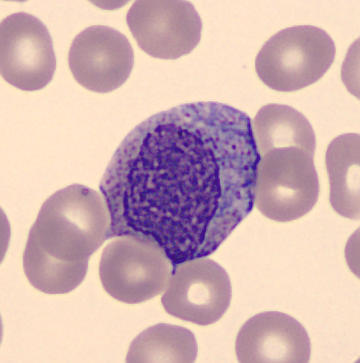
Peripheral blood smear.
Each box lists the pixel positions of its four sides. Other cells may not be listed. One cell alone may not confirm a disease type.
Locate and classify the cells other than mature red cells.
Myelocyte: left=99, top=100, right=259, bottom=265